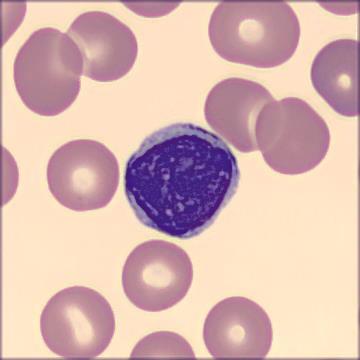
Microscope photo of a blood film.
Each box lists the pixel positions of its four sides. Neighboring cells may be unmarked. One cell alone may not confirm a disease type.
left=122, top=120, right=240, bottom=239: chronic lymphocytic leukemia cell